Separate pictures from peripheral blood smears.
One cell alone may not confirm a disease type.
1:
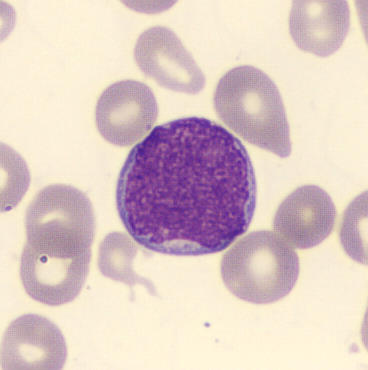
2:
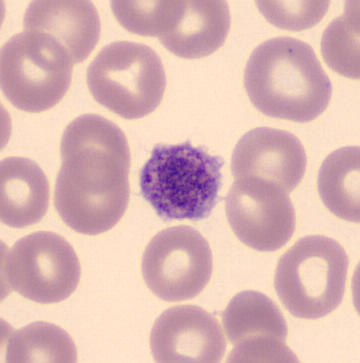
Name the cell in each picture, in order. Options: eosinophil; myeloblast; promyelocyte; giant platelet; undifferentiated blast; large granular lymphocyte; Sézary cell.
1: myeloblast
2: giant platelet